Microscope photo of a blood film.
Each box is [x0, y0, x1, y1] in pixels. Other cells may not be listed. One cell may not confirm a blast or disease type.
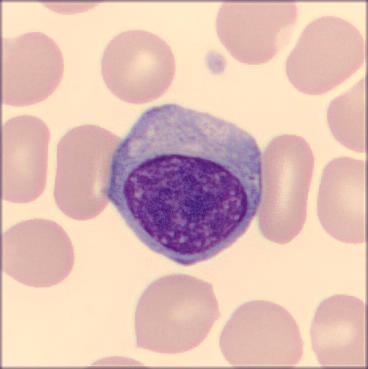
[105, 101, 260, 266]: hyperbasophilic/activated lymphocyte